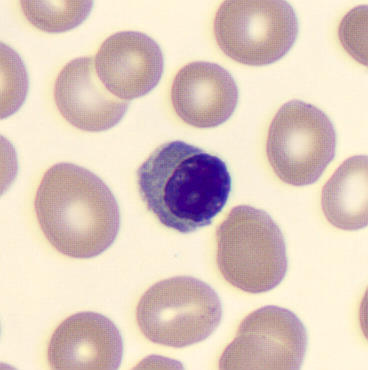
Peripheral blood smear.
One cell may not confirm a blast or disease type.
The cell is an erythroblast.